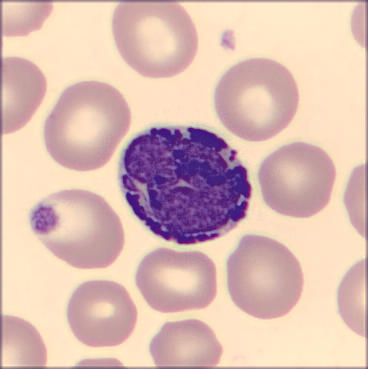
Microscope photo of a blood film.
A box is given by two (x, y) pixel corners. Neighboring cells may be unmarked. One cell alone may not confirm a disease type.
Basophil: (118, 121)-(250, 246)